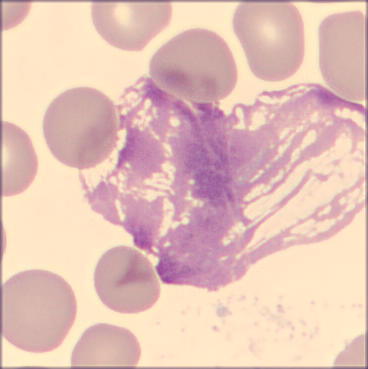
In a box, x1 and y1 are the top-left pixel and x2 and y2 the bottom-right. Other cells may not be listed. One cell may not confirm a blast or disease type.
Blood smear, cell morphology.
Lysed cell: x1=85 y1=79 x2=368 y2=290